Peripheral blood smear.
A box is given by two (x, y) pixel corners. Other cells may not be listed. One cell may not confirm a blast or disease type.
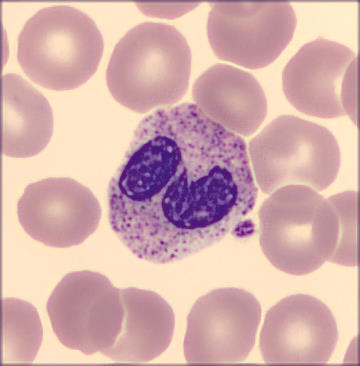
Neutrophil: (106, 103)-(255, 265)